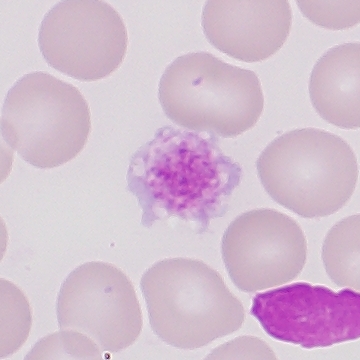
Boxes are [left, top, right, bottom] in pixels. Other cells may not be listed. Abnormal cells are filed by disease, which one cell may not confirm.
Microscope photo of a blood film.
[125, 123, 240, 228]: giant platelet